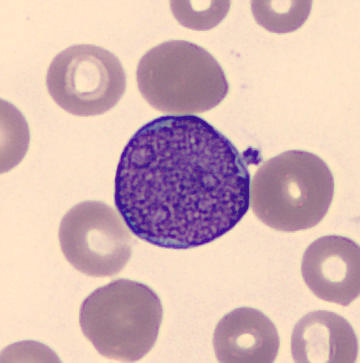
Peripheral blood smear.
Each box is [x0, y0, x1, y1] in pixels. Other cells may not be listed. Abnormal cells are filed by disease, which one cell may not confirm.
[110, 114, 250, 252]: myeloblast